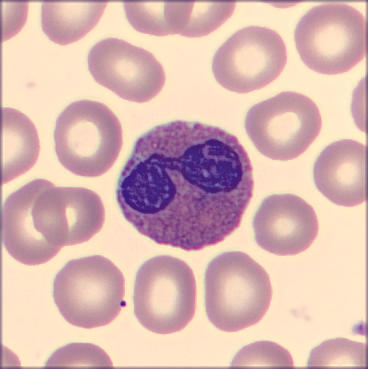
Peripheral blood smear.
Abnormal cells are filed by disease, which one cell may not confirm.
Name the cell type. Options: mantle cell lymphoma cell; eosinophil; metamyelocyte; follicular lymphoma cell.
This is an eosinophil.